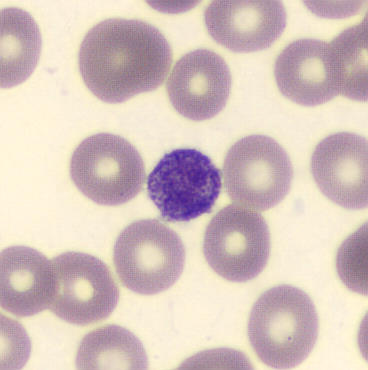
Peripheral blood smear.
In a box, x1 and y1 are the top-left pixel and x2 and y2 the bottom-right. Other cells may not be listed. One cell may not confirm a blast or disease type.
Giant platelet: x1=147 y1=143 x2=221 y2=221